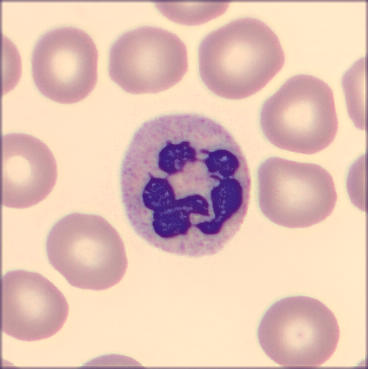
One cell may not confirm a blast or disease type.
Stained blood film.
The cell is a neutrophil.